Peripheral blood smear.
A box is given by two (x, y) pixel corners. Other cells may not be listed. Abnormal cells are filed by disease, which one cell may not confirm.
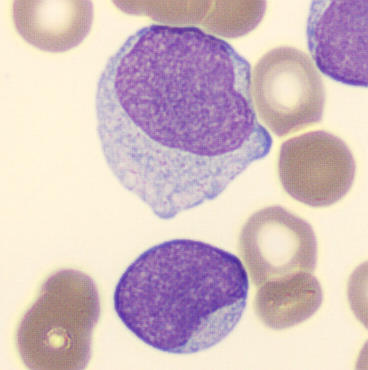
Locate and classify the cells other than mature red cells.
Monoblast: (92, 20)-(269, 224)
Monoblast: (98, 230)-(251, 339)